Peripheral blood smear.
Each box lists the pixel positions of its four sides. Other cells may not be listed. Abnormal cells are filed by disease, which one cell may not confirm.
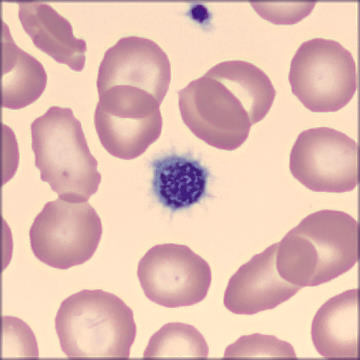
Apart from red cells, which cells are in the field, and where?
Giant platelet: left=137, top=140, right=227, bottom=206